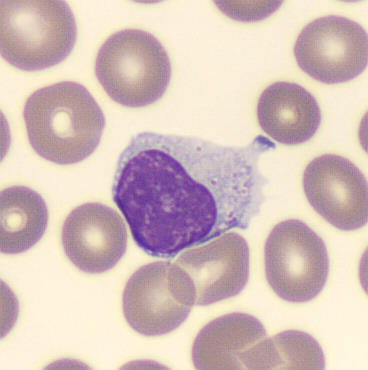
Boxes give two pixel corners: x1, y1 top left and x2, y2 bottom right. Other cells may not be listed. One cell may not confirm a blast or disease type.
Peripheral blood smear.
Large granular lymphocyte: x1=108 y1=127 x2=263 y2=260